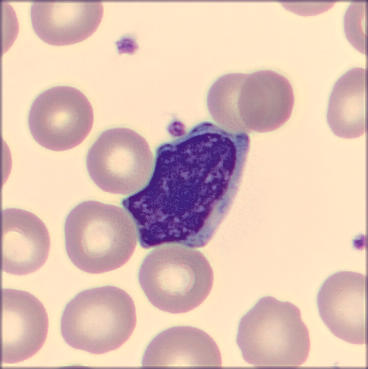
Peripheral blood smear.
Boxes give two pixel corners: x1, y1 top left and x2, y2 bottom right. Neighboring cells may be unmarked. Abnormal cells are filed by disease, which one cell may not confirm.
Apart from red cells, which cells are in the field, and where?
Chronic lymphocytic leukemia cell: x1=123 y1=118 x2=251 y2=251